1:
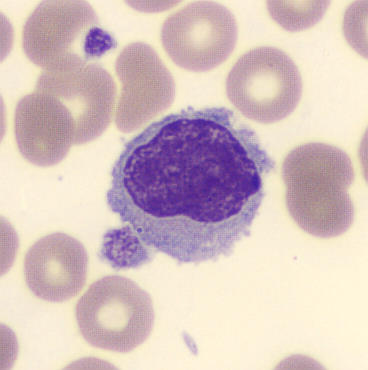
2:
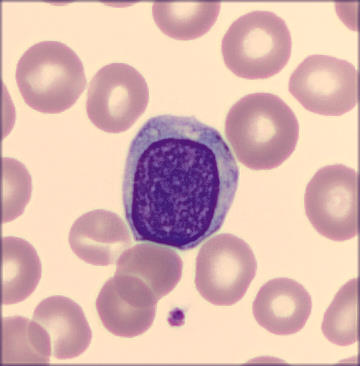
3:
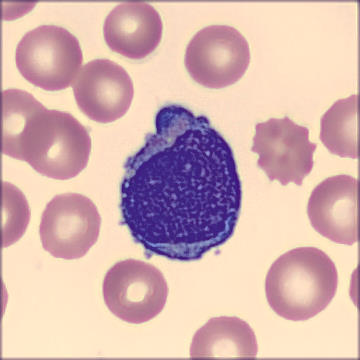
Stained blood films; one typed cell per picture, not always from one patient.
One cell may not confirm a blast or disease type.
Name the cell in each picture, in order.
1: monocyte
2: lymphocyte
3: acute promyelocytic leukemia (AML-M3) cell